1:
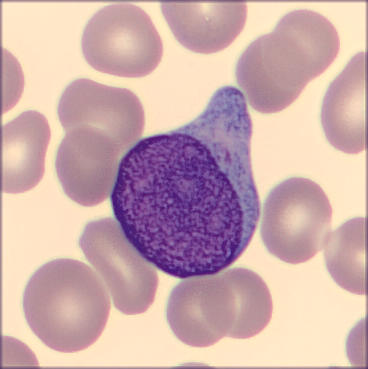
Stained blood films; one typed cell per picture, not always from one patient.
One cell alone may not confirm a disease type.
Myeloblast.
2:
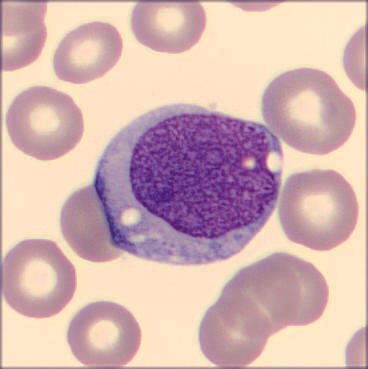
Myeloblast.
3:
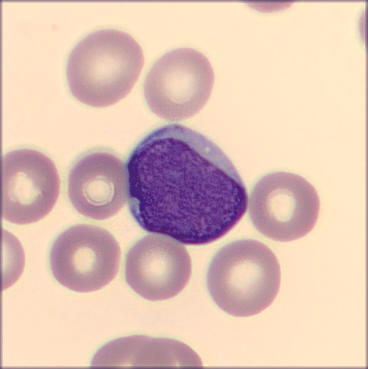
Undifferentiated blast.
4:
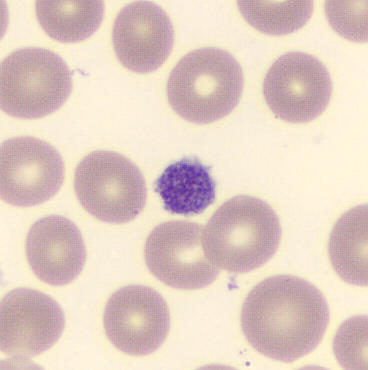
Giant platelet.
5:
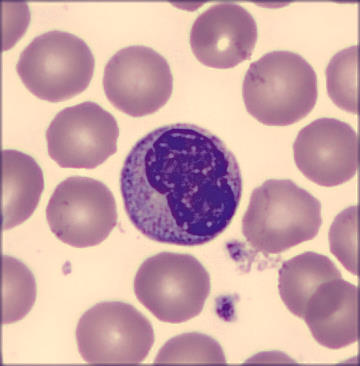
Myelocyte.
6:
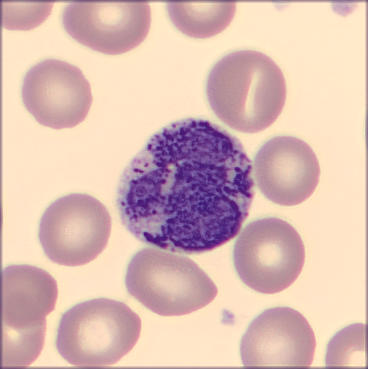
Basophil.